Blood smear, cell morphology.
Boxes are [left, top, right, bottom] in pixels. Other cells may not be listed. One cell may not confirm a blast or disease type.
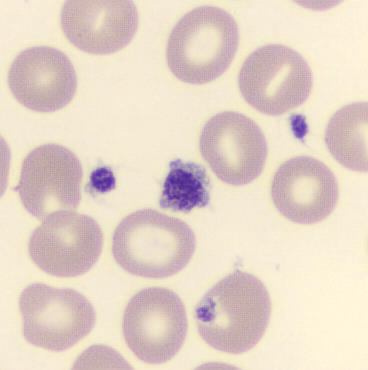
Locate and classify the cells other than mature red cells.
Giant platelet: [149, 145, 219, 220]